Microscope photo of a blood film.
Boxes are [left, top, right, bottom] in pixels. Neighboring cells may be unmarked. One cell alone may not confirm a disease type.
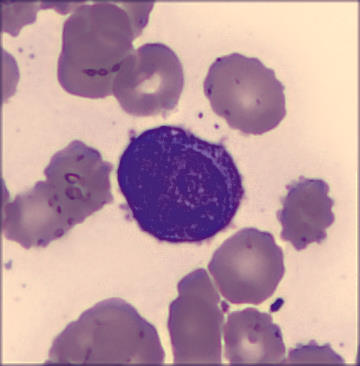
Acute promyelocytic leukemia (AML-M3) cell: [115, 123, 246, 246]